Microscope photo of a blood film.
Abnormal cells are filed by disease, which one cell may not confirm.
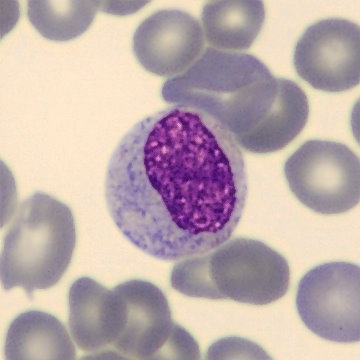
Cell type: monocyte.